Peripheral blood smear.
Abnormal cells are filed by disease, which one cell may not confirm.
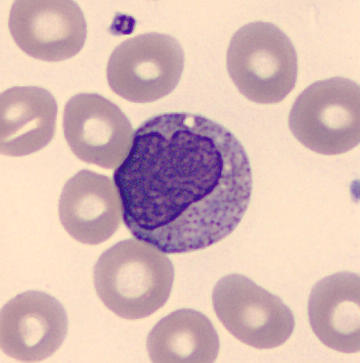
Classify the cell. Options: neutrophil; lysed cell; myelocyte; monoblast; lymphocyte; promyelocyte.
The cell is a myelocyte.